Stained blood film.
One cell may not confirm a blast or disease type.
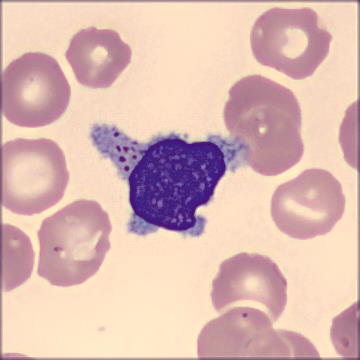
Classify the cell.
The cell is a lysed cell.